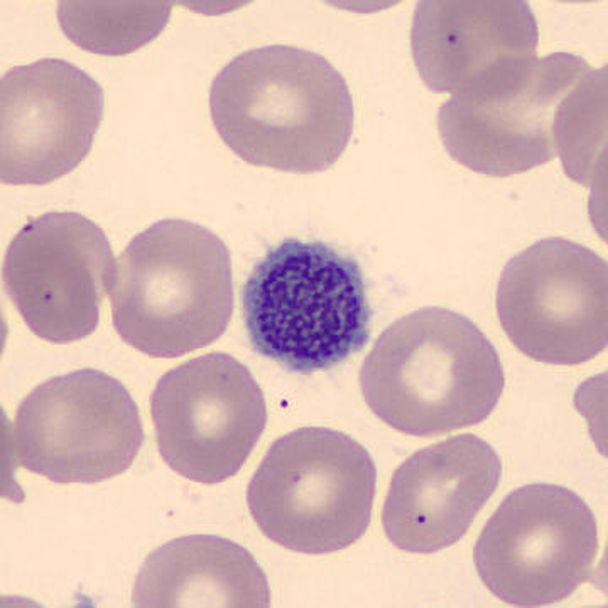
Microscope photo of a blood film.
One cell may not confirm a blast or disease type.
Giant platelet.